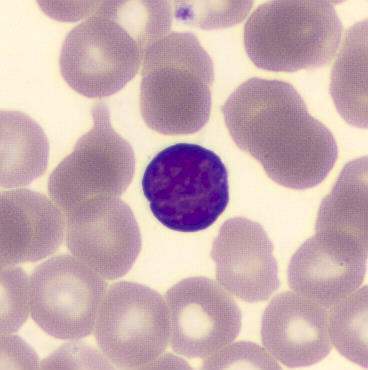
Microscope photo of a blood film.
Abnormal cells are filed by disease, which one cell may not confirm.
Cell type: follicular lymphoma cell.